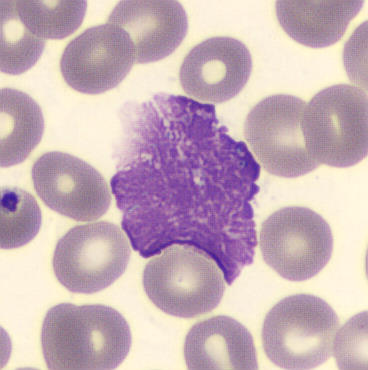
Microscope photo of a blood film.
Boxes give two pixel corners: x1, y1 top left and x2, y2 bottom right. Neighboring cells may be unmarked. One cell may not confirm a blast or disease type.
Lysed cell: x1=110 y1=89 x2=261 y2=290